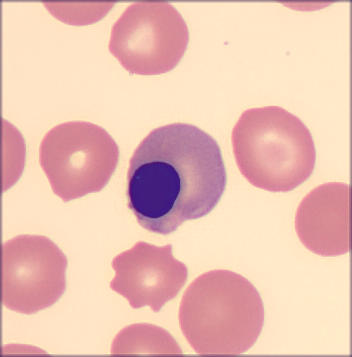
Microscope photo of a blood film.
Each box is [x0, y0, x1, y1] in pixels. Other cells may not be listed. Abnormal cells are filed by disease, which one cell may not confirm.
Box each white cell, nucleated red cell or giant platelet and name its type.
Erythroblast: [125, 121, 227, 234]